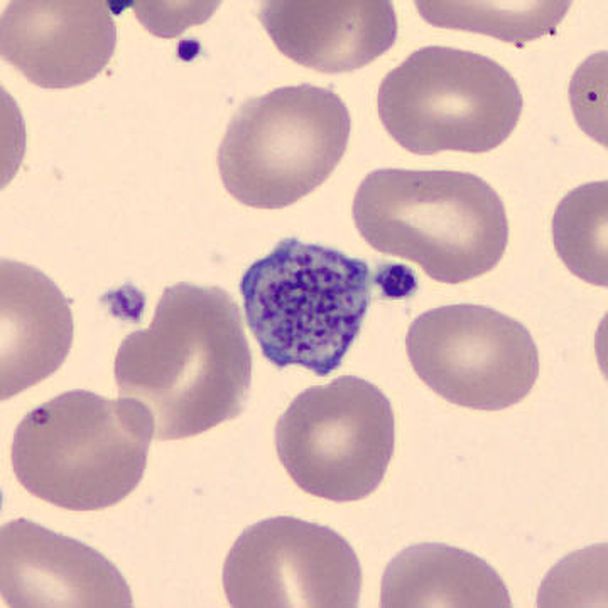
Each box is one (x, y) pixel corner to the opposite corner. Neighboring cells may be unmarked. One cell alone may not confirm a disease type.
Blood smear, cell morphology.
Giant platelet: (237, 236) to (377, 376)